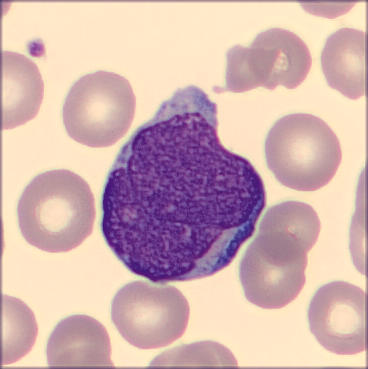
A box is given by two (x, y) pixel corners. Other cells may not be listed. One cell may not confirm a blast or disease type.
Microscope photo of a blood film.
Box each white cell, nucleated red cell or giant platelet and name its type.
Lymphoblast: (96, 84)-(263, 288)